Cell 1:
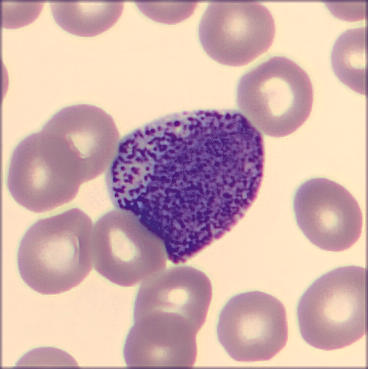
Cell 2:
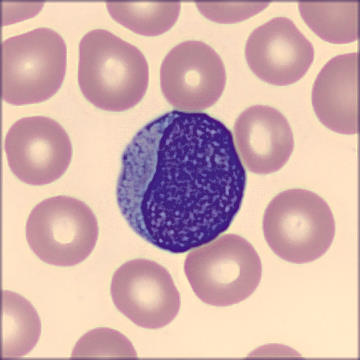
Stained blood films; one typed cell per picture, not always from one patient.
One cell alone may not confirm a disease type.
Cell 1: myelocyte
Cell 2: myeloblast